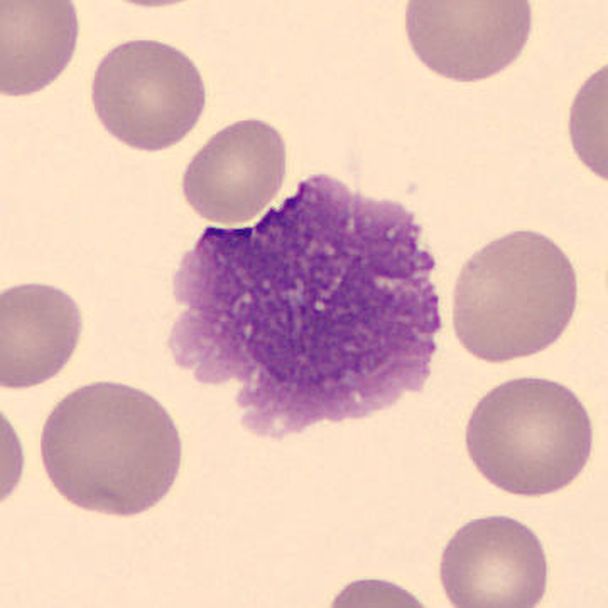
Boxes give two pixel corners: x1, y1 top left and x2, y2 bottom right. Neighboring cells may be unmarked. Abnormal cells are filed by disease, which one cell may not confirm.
Stained blood film.
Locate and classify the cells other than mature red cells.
Lysed cell: x1=169 y1=175 x2=444 y2=438